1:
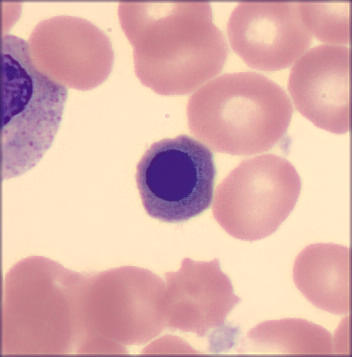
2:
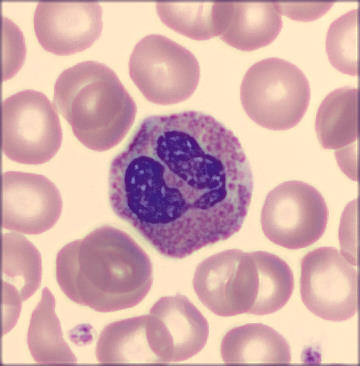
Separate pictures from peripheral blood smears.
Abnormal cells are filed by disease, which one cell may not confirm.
1: erythroblast
2: eosinophil